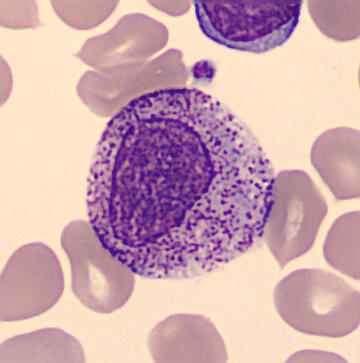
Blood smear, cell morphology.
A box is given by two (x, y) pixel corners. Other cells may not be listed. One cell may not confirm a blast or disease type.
(84, 86)-(271, 284): promyelocyte